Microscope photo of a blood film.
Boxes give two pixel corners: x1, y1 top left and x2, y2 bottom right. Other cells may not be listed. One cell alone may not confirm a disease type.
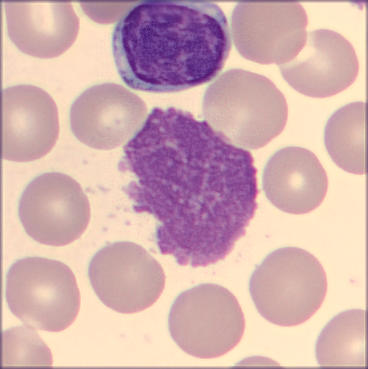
x1=107 y1=0 x2=230 y2=80: marginal zone lymphoma cell
x1=121 y1=106 x2=260 y2=268: lysed cell